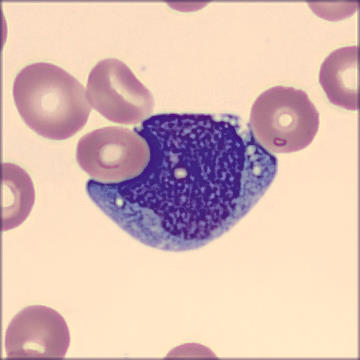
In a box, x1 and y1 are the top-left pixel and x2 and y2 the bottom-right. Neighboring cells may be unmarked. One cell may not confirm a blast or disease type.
Blood smear, cell morphology.
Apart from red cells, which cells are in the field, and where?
Undifferentiated blast: x1=84 y1=110 x2=279 y2=254